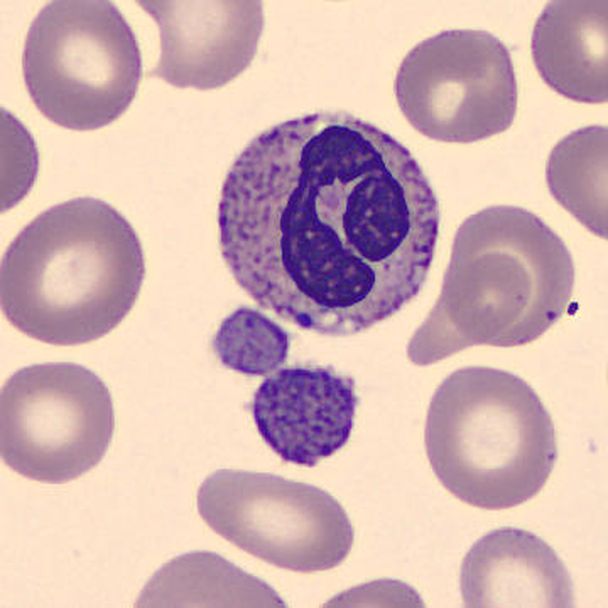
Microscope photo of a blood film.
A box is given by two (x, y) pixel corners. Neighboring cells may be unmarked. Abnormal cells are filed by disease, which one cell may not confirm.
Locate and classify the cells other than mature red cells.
Neutrophil: (213, 108)-(441, 339)